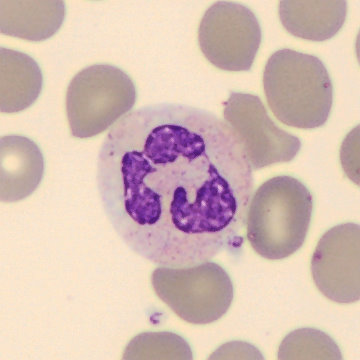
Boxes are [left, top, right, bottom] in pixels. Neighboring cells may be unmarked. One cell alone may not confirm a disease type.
Blood smear, cell morphology.
Neutrophil: [95, 98, 255, 268]